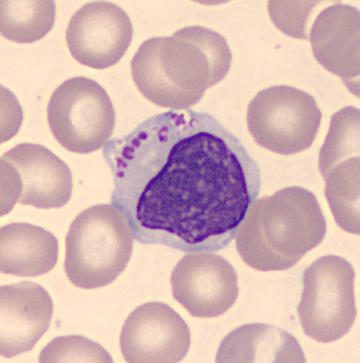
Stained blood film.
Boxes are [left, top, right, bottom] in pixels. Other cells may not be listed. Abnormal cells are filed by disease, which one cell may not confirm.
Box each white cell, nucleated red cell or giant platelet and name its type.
Large granular lymphocyte: [103, 106, 260, 253]